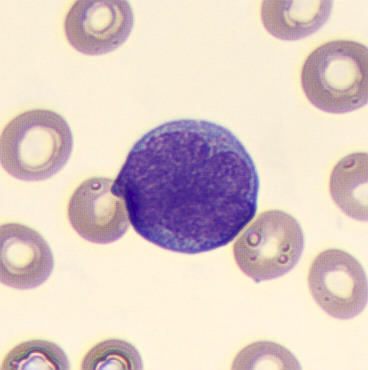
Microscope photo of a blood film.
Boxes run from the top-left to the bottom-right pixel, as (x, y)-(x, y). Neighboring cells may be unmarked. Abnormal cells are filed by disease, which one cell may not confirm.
Acute promyelocytic leukemia (AML-M3) cell: (111, 115)-(263, 258)